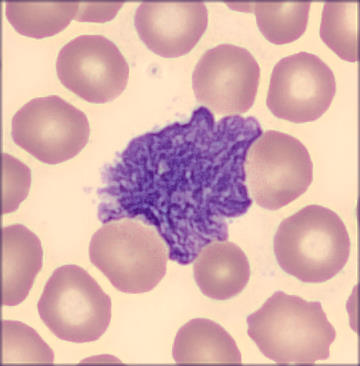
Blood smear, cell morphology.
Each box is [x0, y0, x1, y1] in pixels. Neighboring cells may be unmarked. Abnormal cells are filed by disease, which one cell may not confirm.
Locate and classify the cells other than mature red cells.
Lysed cell: [95, 104, 261, 265]